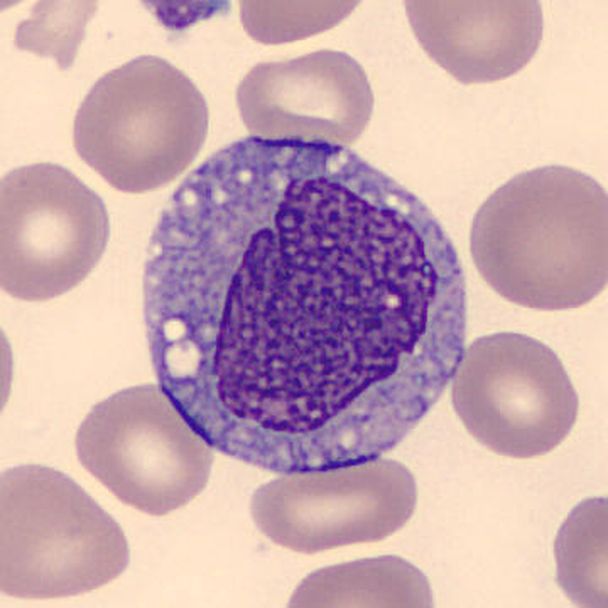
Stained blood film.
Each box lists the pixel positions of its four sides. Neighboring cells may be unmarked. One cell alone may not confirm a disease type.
left=138, top=128, right=463, bottom=474: monoblast